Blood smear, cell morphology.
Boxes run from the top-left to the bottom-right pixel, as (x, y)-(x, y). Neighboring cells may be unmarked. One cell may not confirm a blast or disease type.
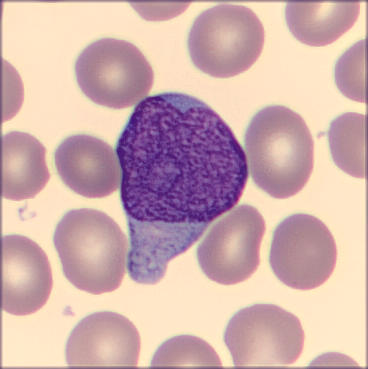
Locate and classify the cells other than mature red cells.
Myeloblast: (112, 89)-(247, 287)